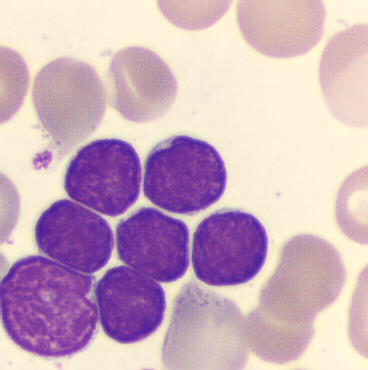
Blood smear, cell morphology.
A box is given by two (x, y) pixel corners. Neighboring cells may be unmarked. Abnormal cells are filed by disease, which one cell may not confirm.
Lysed cell: (0, 244)-(98, 353)
Follicular lymphoma cell: (12, 172)-(109, 257)
Follicular lymphoma cell: (61, 136)-(140, 215)
Follicular lymphoma cell: (115, 207)-(189, 282)
Follicular lymphoma cell: (139, 132)-(229, 215)
Follicular lymphoma cell: (188, 207)-(271, 288)
6 cells are marked: follicular lymphoma cell (5) and lysed cell (1).